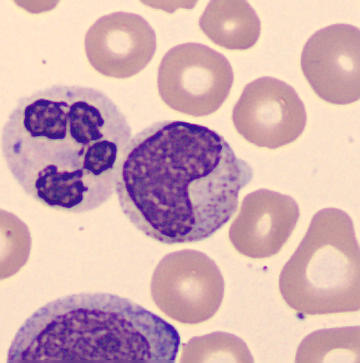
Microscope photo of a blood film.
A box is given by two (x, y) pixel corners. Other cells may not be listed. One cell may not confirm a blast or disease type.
Metamyelocyte: (109, 112)-(236, 238)